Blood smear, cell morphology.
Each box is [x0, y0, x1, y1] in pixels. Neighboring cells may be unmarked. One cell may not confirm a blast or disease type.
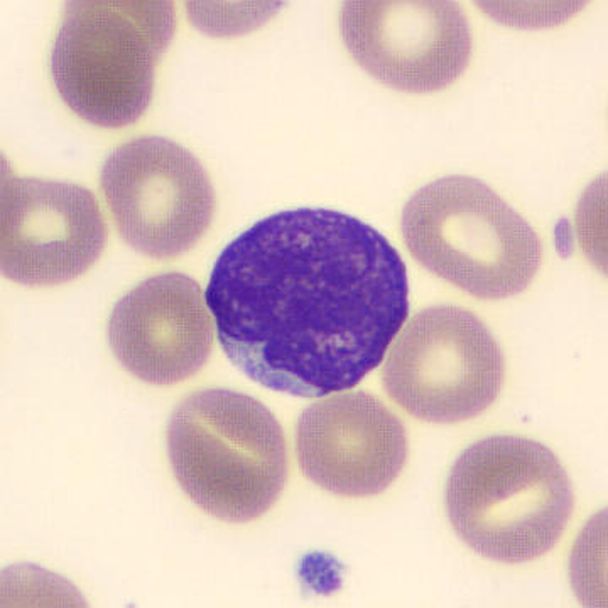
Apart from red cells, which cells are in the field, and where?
Myeloblast: [204, 199, 413, 399]